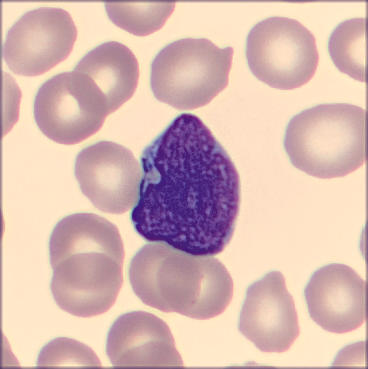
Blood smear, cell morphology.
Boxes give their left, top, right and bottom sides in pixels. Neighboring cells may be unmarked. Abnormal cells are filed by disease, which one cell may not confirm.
Lymphoblast: left=129, top=111, right=242, bottom=258